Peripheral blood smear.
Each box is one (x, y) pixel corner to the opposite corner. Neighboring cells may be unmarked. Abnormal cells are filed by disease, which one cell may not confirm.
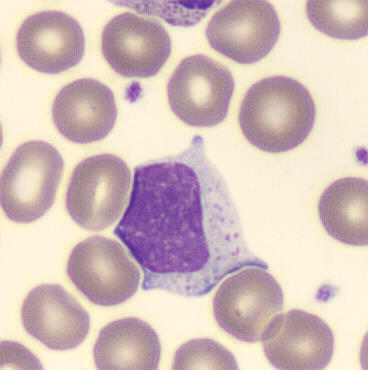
Large granular lymphocyte: (92, 0) to (249, 30)
Large granular lymphocyte: (113, 137) to (246, 298)